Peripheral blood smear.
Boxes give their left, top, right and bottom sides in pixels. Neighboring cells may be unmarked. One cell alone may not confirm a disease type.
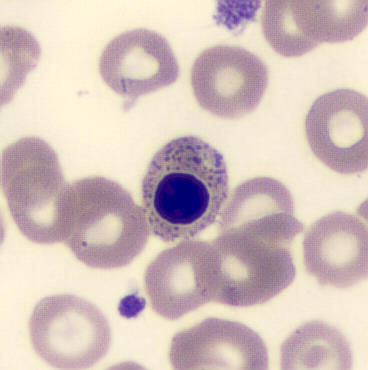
Erythroblast: left=140, top=134, right=229, bottom=241